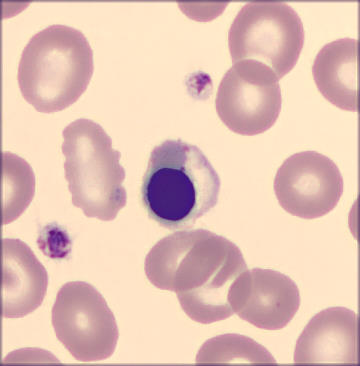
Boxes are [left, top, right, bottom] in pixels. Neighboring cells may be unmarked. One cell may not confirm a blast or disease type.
Microscope photo of a blood film.
Erythroblast: [141, 138, 219, 229]